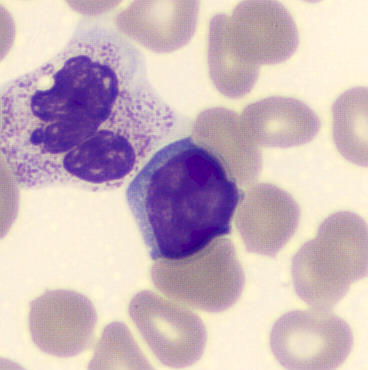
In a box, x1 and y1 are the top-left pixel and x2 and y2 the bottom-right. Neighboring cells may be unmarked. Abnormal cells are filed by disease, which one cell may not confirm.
Blood smear, cell morphology.
Neutrophil: x1=11 y1=39 x2=190 y2=186
Chronic lymphocytic leukemia cell: x1=126 y1=136 x2=242 y2=262